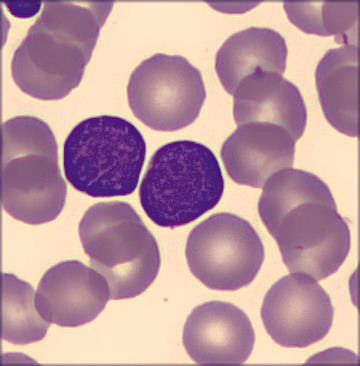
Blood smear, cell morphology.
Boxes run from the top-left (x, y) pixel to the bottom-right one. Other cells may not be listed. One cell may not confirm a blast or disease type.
(60, 114) to (145, 197): follicular lymphoma cell
(139, 138) to (223, 226): follicular lymphoma cell